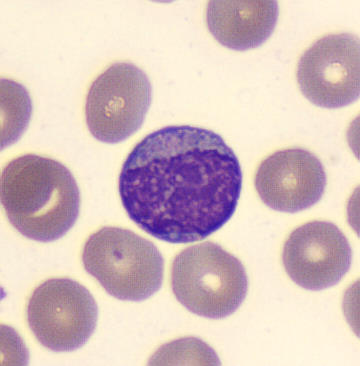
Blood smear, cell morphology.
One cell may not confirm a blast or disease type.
This is a lymphocyte.